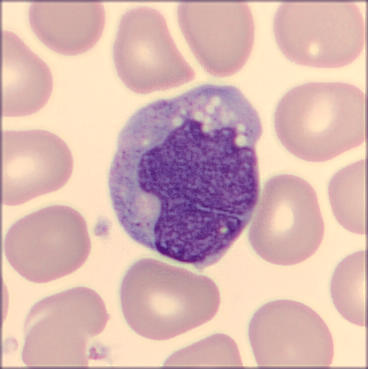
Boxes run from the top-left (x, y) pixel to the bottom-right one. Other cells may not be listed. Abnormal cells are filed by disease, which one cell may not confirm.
Blood smear, cell morphology.
Monocyte: (106, 84) to (263, 268)